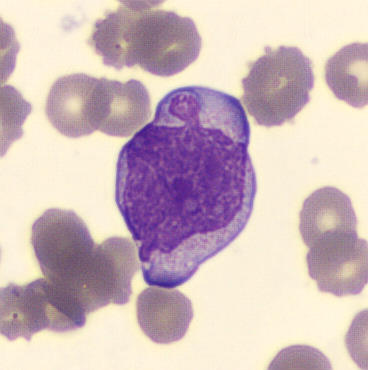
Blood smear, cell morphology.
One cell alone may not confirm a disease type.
Acute promyelocytic leukemia (AML-M3) cell.